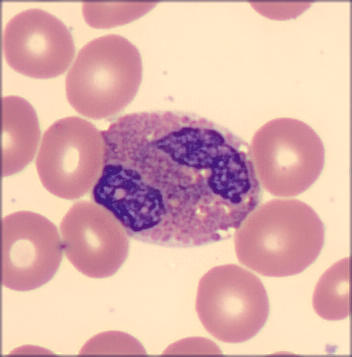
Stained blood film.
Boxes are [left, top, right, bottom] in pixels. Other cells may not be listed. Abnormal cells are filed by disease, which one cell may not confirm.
Eosinophil: [91, 105, 262, 250]